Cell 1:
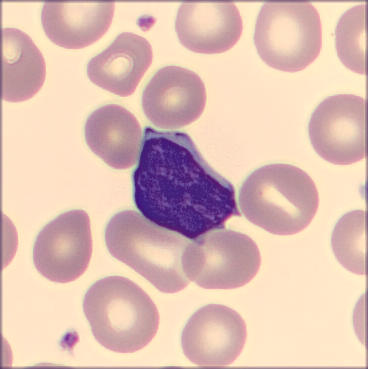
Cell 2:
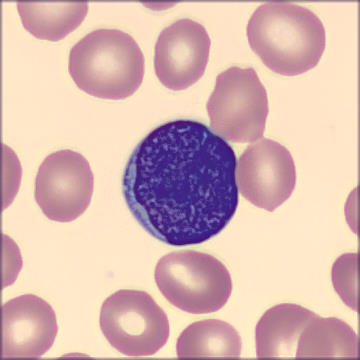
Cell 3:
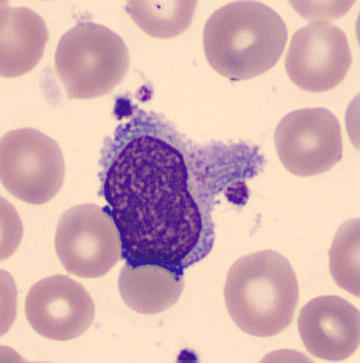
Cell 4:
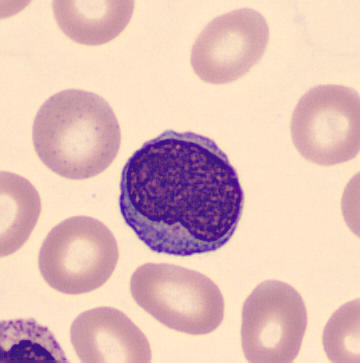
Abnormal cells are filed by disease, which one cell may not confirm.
Separate pictures from peripheral blood smears.
Cell 1: chronic lymphocytic leukemia cell
Cell 2: undifferentiated blast
Cell 3: large granular lymphocyte
Cell 4: marginal zone lymphoma cell